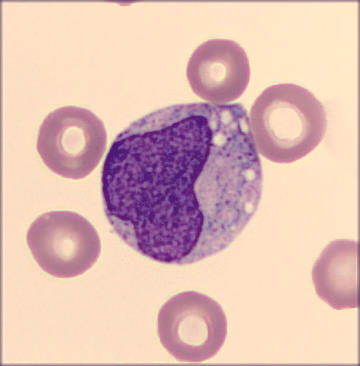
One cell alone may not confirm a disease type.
Stained blood film.
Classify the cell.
Monocyte.